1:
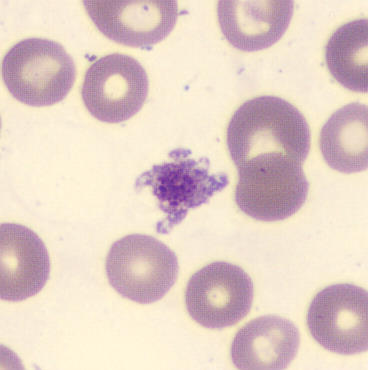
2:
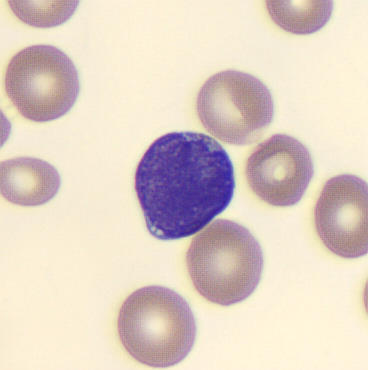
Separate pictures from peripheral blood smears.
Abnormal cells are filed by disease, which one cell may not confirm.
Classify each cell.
1: giant platelet
2: undifferentiated blast